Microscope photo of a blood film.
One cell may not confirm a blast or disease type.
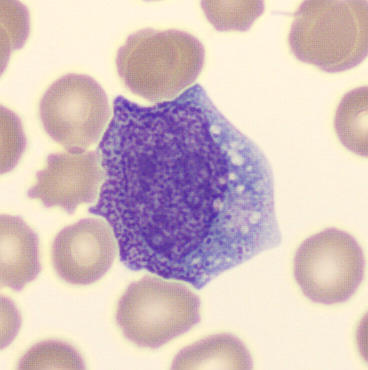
Classified as a promyelocyte.